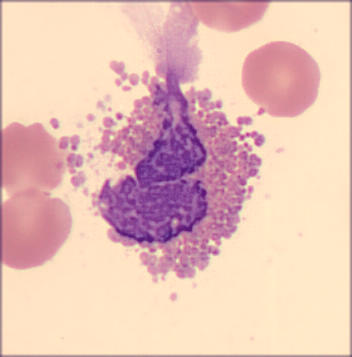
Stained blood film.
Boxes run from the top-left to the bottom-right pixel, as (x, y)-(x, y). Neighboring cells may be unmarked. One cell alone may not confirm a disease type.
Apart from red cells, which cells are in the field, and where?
Eosinophil: (94, 86)-(262, 284)